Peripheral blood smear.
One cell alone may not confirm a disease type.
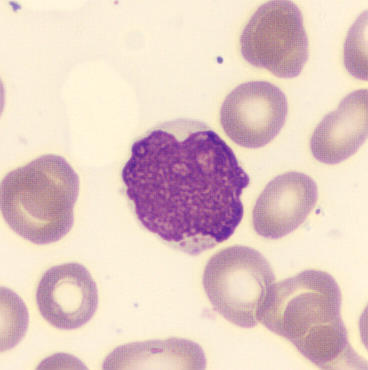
This is a lymphoblast.